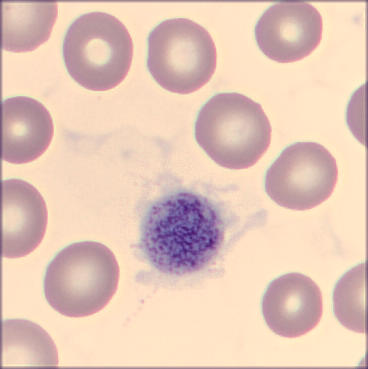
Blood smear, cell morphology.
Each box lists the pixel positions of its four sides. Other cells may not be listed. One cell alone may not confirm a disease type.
Giant platelet: left=137, top=189, right=226, bottom=281